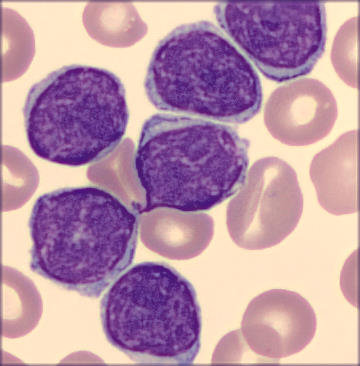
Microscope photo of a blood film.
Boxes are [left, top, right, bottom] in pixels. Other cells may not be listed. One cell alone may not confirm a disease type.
6 cells are marked: chronic lymphocytic leukemia cell (6).
[22, 63, 129, 165]: chronic lymphocytic leukemia cell
[26, 184, 136, 298]: chronic lymphocytic leukemia cell
[99, 261, 203, 364]: chronic lymphocytic leukemia cell
[132, 113, 248, 211]: chronic lymphocytic leukemia cell
[144, 21, 260, 125]: chronic lymphocytic leukemia cell
[217, 1, 331, 80]: chronic lymphocytic leukemia cell